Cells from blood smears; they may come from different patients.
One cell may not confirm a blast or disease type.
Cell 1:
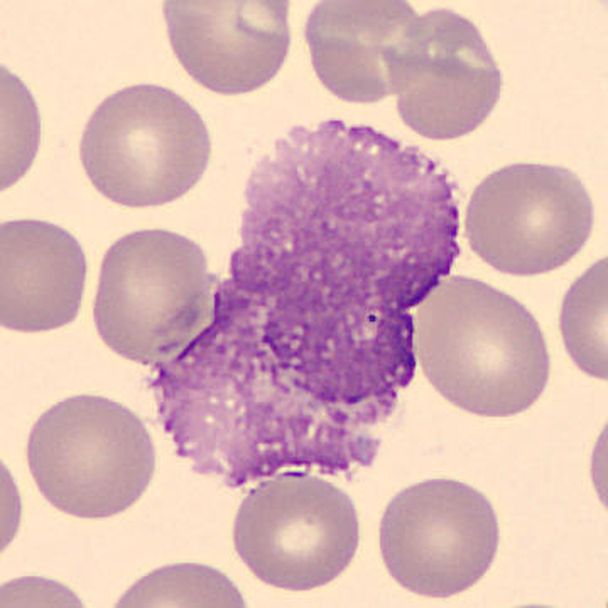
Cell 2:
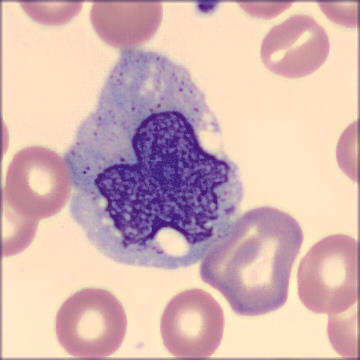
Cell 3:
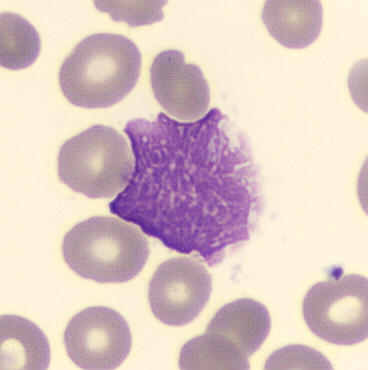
Cell 1: lysed cell
Cell 2: monocyte
Cell 3: lysed cell